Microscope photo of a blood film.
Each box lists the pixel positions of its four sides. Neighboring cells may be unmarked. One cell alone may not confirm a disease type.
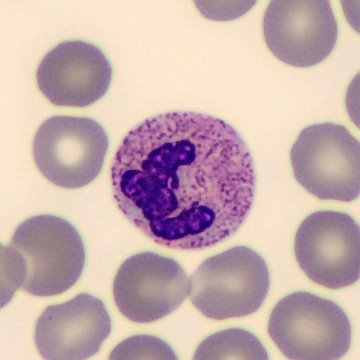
Neutrophil: left=108, top=106, right=260, bottom=252